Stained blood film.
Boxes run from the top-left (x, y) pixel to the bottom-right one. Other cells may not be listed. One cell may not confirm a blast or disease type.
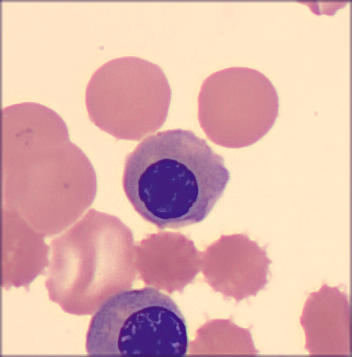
Erythroblast: (84, 288) to (189, 356)
Erythroblast: (122, 129) to (229, 229)